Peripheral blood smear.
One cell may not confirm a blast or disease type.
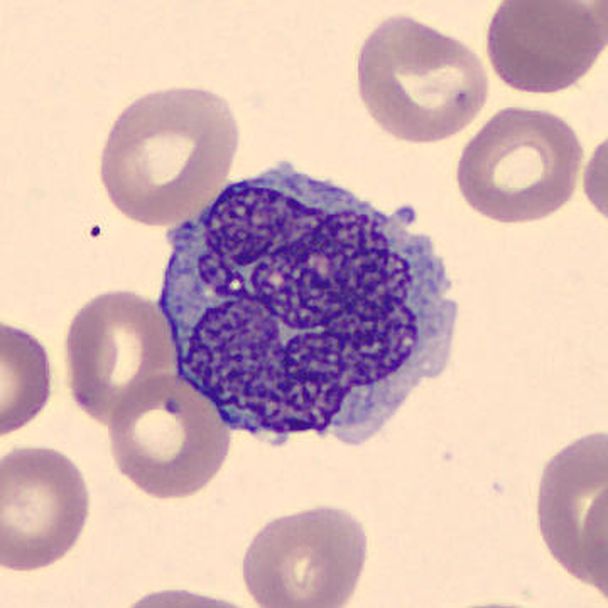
Monoblast.